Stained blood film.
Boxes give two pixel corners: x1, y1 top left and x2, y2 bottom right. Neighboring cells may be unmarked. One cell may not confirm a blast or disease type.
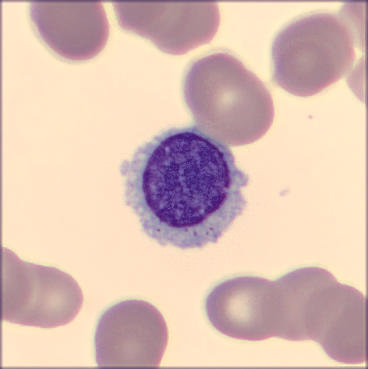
Large granular lymphocyte: x1=120 y1=125 x2=247 y2=251